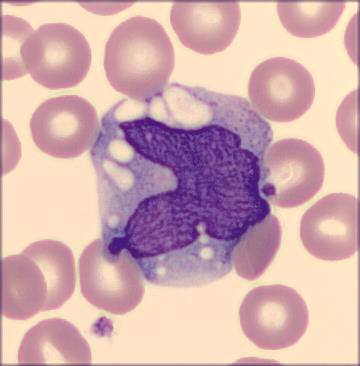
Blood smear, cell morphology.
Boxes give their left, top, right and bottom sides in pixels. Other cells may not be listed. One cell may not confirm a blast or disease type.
Monocyte: left=90, top=76, right=276, bottom=290